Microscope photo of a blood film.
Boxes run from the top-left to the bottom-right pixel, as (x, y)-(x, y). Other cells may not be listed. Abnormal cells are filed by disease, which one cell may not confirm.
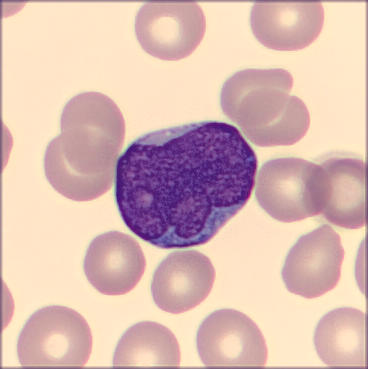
(113, 119)-(259, 250): lymphoblast